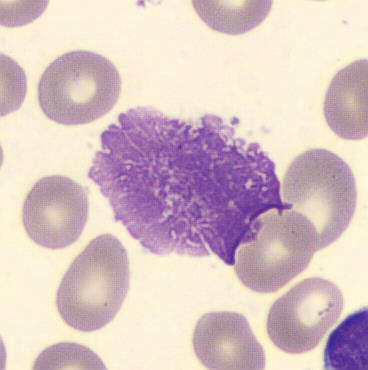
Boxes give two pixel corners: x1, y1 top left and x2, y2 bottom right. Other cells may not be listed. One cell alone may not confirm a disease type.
Blood smear, cell morphology.
x1=87 y1=102 x2=277 y2=264: lysed cell